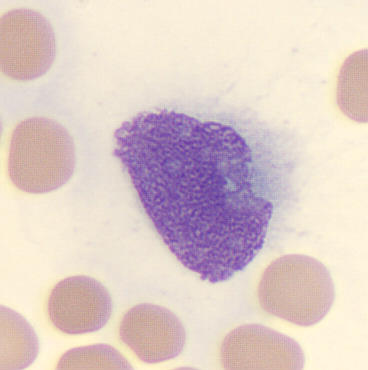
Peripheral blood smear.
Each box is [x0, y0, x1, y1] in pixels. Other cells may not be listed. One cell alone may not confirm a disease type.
[113, 90, 297, 286]: lysed cell